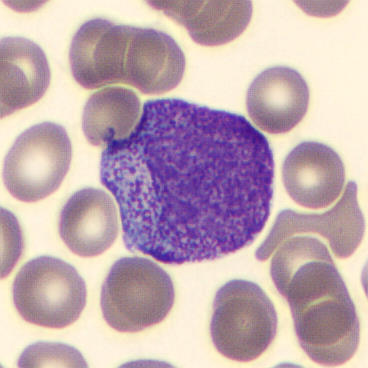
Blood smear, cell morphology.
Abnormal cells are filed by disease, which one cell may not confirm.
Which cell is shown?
This is a promyelocyte.